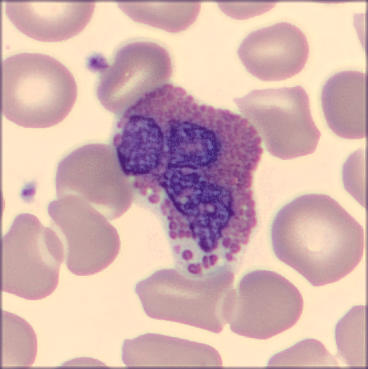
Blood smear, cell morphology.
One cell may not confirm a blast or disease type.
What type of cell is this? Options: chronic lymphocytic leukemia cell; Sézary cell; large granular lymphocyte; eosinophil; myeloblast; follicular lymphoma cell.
This is an eosinophil.